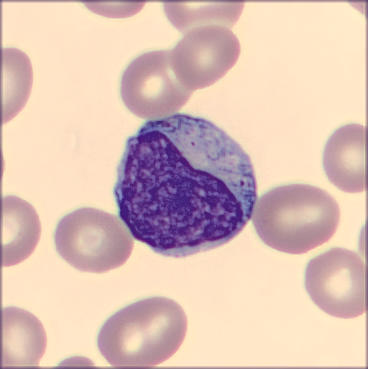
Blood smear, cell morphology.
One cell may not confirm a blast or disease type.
This is a large granular lymphocyte.